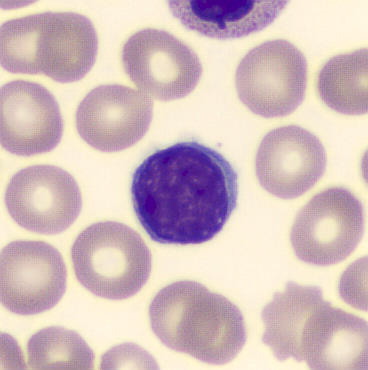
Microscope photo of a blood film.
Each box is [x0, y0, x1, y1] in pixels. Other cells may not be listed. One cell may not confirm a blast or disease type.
Marginal zone lymphoma cell: [129, 135, 241, 248]